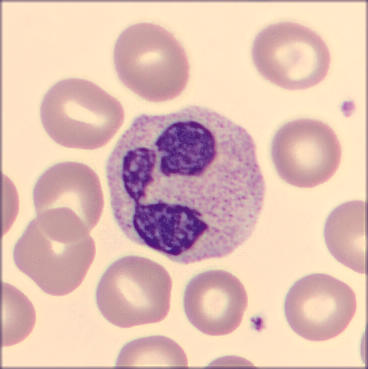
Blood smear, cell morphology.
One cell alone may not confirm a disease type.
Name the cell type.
The cell is a neutrophil.